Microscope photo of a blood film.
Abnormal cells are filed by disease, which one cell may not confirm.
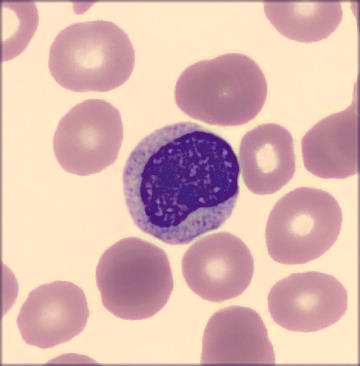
Classified as a metamyelocyte.